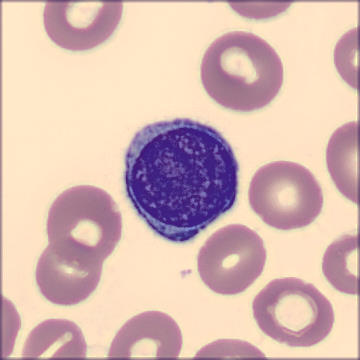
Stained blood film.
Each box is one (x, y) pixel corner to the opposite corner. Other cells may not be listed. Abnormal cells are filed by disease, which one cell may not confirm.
Lymphocyte: (122, 115) to (241, 242)